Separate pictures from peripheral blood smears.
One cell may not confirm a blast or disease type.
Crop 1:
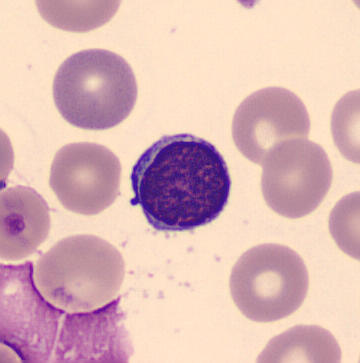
Chronic lymphocytic leukemia cell.
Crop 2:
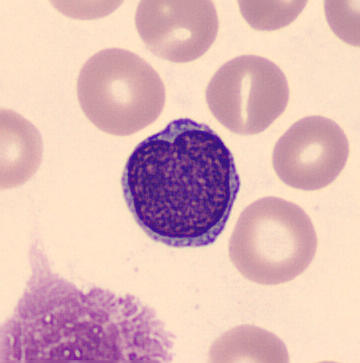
Marginal zone lymphoma cell.
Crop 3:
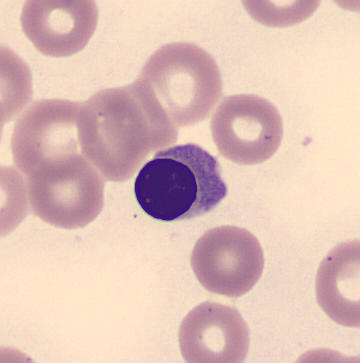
Erythroblast.
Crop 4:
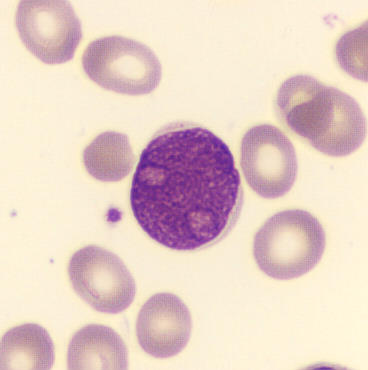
Lymphoblast.